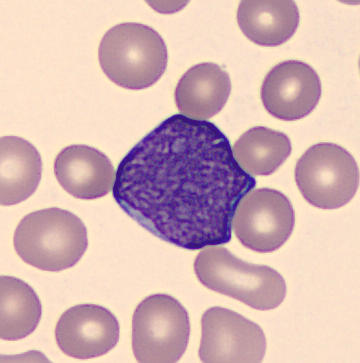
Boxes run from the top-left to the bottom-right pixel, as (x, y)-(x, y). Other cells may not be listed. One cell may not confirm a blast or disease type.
Microscope photo of a blood film.
Lymphoblast: (110, 113)-(254, 253)